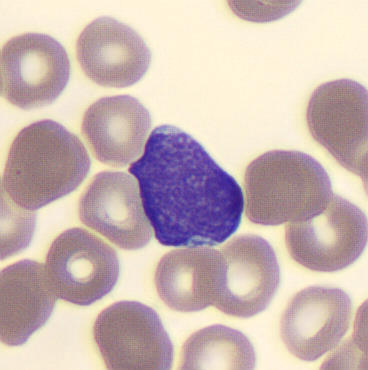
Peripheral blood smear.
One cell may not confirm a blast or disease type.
The cell is an undifferentiated blast.